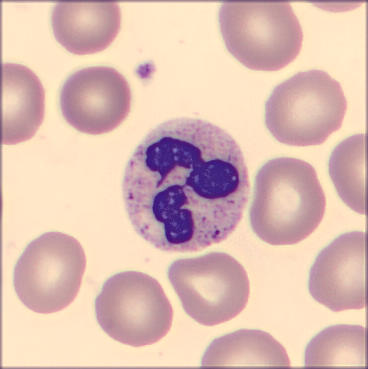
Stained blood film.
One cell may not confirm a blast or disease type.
This is a neutrophil.